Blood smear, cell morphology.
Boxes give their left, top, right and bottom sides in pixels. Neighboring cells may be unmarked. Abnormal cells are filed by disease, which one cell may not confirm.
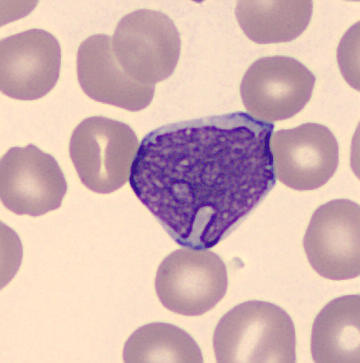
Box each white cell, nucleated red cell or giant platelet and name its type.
Mantle cell lymphoma cell: left=127, top=108, right=277, bottom=252